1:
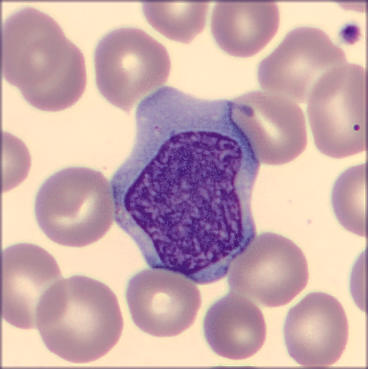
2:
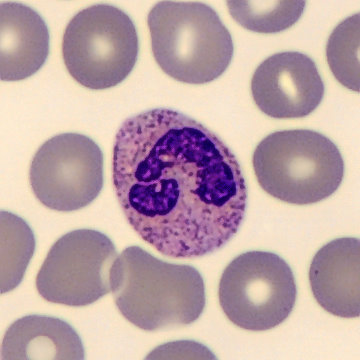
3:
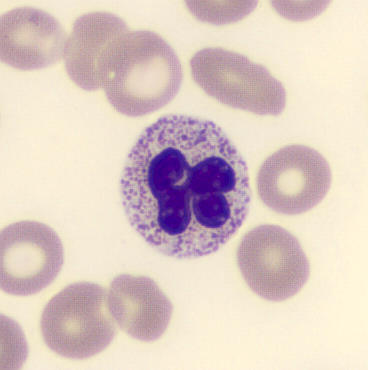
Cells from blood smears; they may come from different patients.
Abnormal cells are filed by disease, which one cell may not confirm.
1: hyperbasophilic/activated lymphocyte
2: neutrophil
3: neutrophil